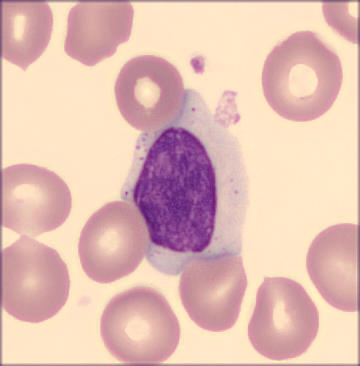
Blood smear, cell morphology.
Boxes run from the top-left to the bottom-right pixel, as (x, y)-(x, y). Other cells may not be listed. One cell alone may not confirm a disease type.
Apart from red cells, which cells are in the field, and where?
Large granular lymphocyte: (121, 91)-(250, 275)